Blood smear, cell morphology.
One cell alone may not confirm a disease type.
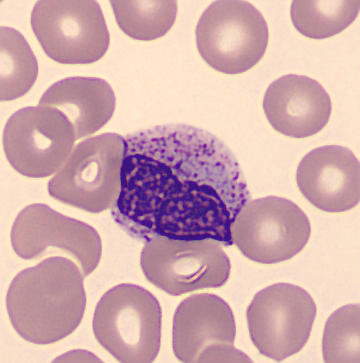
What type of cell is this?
Metamyelocyte.